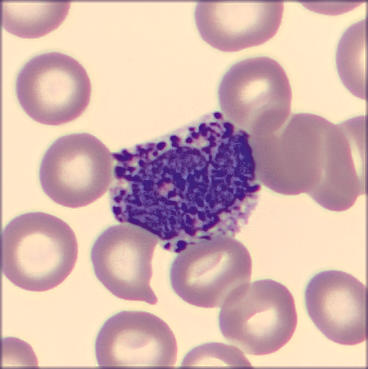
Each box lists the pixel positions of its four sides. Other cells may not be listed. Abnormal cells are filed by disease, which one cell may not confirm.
Peripheral blood smear.
Basophil: left=107, top=109, right=262, bottom=253